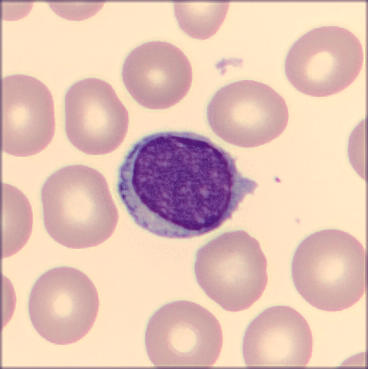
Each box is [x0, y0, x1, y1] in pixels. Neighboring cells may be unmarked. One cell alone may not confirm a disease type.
Microscope photo of a blood film.
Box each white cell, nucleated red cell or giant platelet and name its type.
Lymphocyte: [116, 126, 246, 242]